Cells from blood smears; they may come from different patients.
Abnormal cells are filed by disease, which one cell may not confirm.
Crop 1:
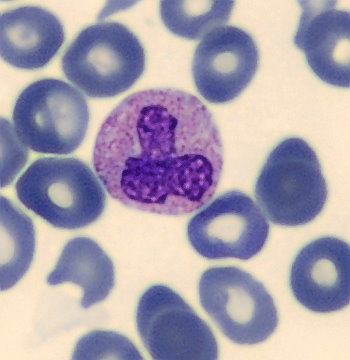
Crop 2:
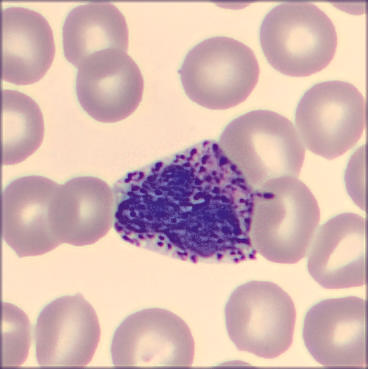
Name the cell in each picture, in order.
Crop 1: neutrophil
Crop 2: basophil